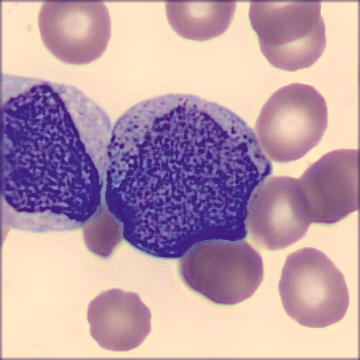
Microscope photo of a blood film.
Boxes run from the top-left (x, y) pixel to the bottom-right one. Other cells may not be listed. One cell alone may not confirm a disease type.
Acute promyelocytic leukemia (AML-M3) cell: (0, 66) to (97, 239)
Acute promyelocytic leukemia (AML-M3) cell: (102, 91) to (268, 259)